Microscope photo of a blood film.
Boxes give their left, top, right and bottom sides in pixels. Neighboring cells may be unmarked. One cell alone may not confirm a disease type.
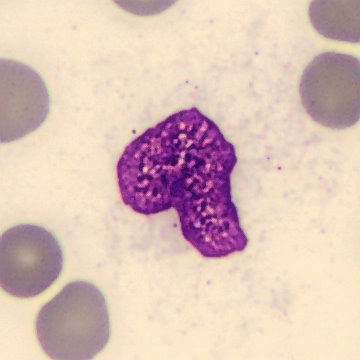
Lysed cell: left=113, top=105, right=251, bottom=262